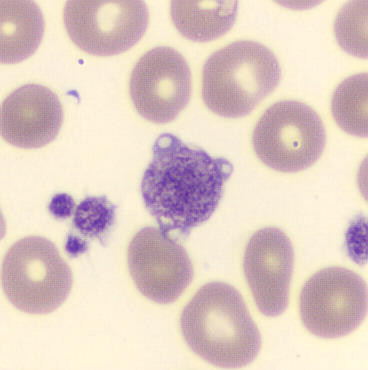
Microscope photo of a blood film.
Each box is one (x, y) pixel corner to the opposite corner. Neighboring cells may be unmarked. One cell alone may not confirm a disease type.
(138, 130) to (232, 236): giant platelet